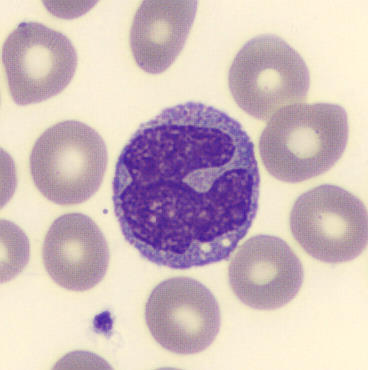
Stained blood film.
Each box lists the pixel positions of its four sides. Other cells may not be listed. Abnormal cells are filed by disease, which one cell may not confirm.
Monocyte: left=109, top=100, right=263, bottom=271